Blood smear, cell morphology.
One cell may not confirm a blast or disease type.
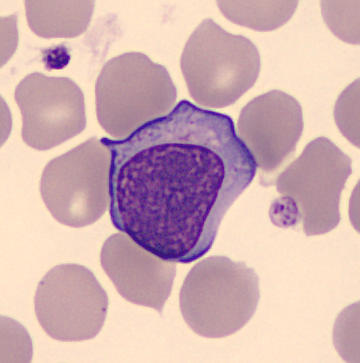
This is a hyperbasophilic/activated lymphocyte.